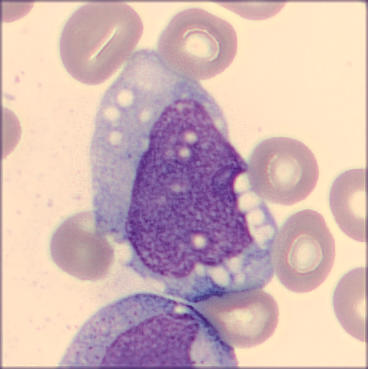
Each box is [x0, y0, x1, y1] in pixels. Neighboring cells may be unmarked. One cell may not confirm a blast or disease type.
Stained blood film.
Monoblast: [52, 300, 234, 369]
Monoblast: [88, 48, 279, 308]